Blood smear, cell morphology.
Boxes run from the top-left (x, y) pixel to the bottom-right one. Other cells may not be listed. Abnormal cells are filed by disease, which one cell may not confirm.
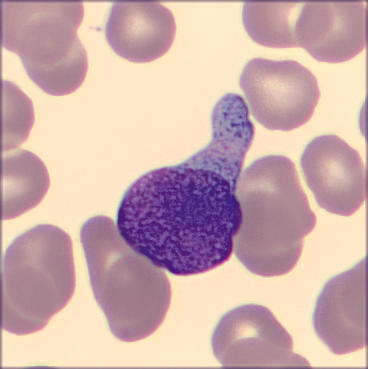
(115, 78) to (247, 216): myeloblast